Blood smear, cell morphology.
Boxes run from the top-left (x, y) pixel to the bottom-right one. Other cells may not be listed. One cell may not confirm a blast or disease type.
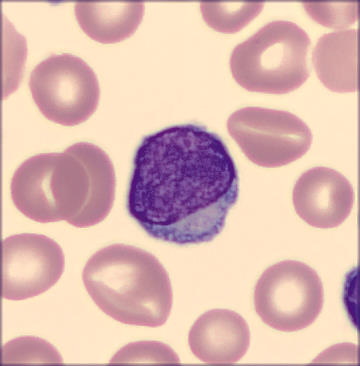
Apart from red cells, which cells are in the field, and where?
Chronic lymphocytic leukemia cell: (124, 120) to (240, 247)
Chronic lymphocytic leukemia cell: (338, 255) to (358, 342)